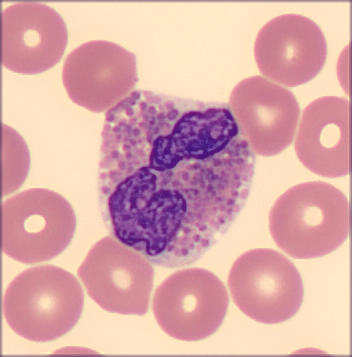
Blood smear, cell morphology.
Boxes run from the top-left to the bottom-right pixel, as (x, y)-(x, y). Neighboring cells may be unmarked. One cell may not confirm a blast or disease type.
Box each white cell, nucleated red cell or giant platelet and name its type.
Eosinophil: (95, 85)-(256, 270)